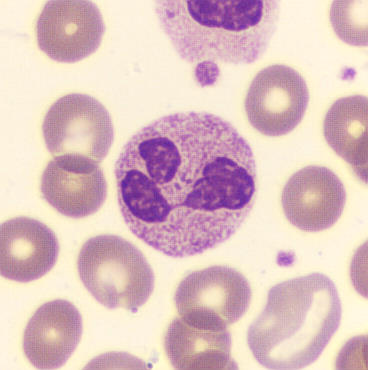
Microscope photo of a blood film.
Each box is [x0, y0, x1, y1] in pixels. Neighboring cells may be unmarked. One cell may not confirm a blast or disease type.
Neutrophil: [112, 108, 260, 260]